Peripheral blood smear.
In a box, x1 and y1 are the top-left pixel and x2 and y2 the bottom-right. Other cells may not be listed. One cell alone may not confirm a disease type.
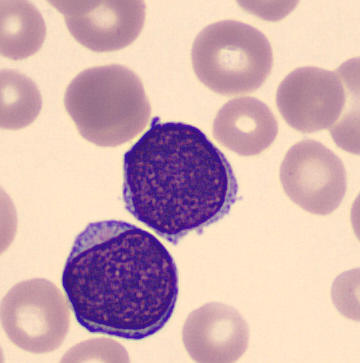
x1=60 y1=217 x2=179 y2=340: lymphoblast
x1=122 y1=118 x2=238 y2=243: lymphoblast